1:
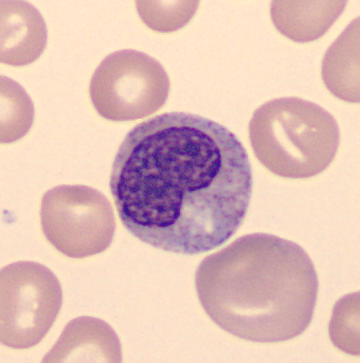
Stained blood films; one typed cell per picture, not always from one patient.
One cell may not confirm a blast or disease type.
Metamyelocyte.
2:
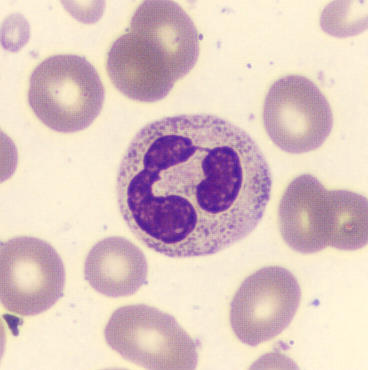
Neutrophil.
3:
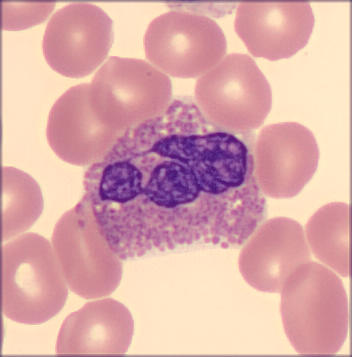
Eosinophil.